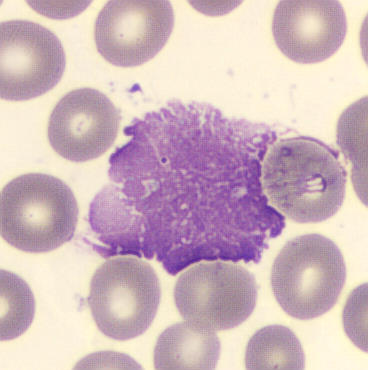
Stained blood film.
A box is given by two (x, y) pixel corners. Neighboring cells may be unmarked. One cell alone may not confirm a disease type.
Lysed cell: (85, 97)-(290, 278)